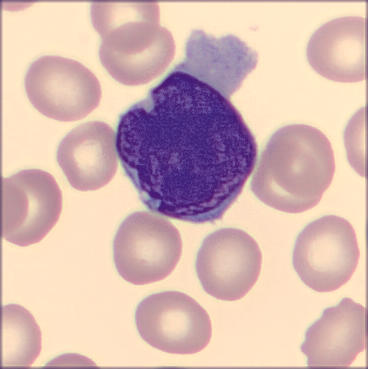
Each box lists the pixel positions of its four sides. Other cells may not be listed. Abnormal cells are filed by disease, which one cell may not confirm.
Microscope photo of a blood film.
left=112, top=36, right=260, bottom=225: Sézary cell